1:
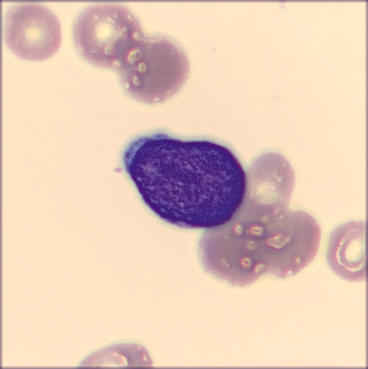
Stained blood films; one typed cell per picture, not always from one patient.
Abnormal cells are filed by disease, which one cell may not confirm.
Lymphoblast.
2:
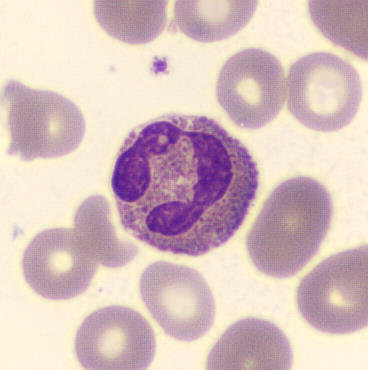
Eosinophil.